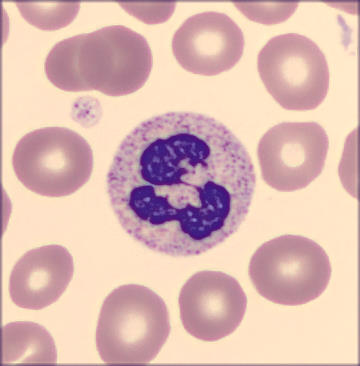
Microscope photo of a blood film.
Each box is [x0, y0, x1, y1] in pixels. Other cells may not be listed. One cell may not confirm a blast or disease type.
Neutrophil: [104, 107, 254, 257]